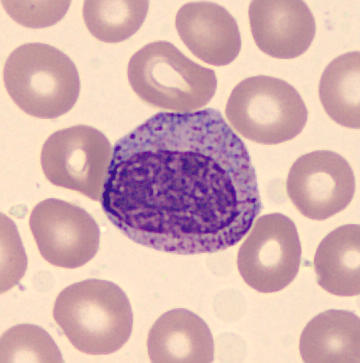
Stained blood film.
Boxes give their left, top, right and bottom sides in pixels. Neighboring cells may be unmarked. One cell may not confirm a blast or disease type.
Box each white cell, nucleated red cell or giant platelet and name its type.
Myelocyte: left=97, top=102, right=260, bottom=257